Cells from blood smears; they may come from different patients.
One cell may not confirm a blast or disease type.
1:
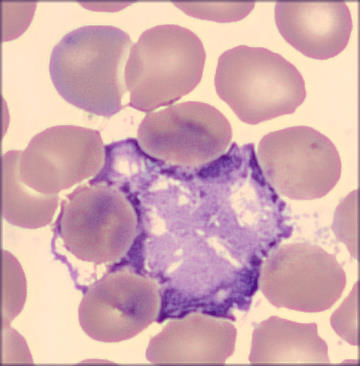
Lysed cell.
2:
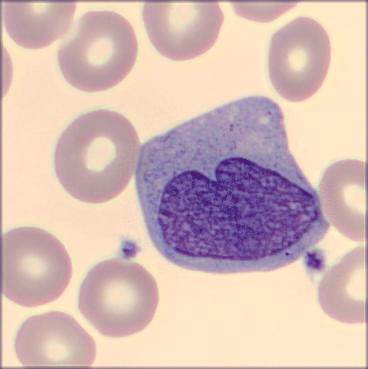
Monocyte.
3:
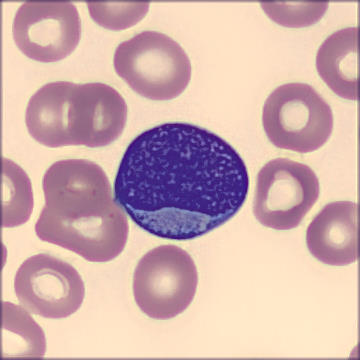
Myeloblast.
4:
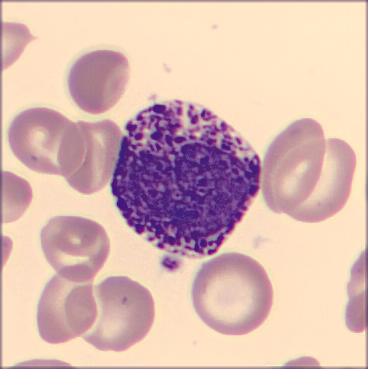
Basophil.
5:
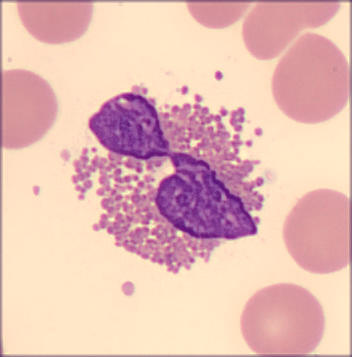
Eosinophil.
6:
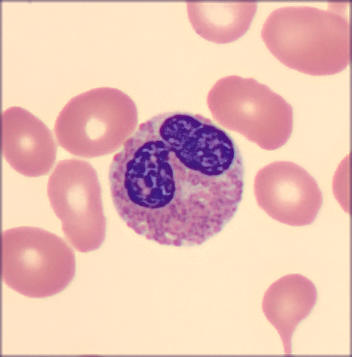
Eosinophil.